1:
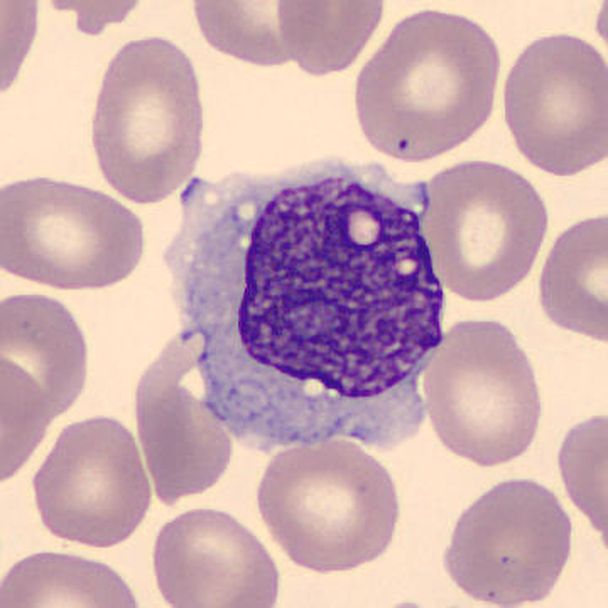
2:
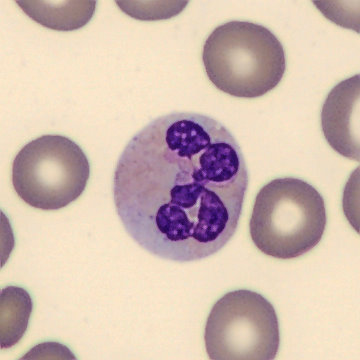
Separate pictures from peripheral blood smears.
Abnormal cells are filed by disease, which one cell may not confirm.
1: marginal zone lymphoma cell
2: neutrophil